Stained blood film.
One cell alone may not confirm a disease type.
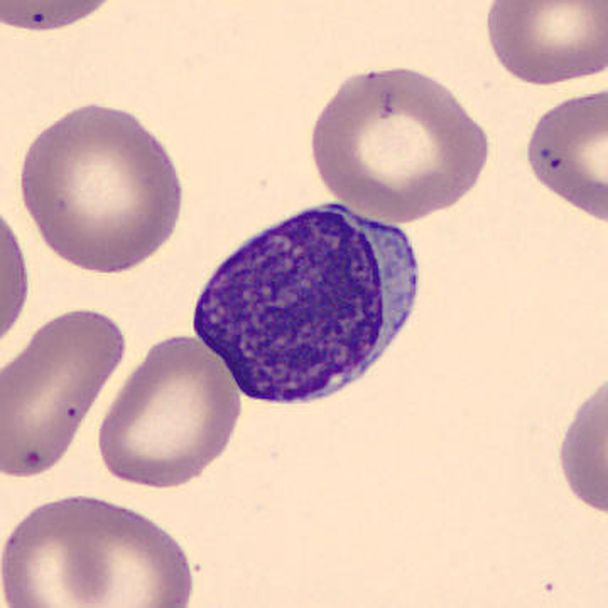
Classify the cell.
Lymphocyte.